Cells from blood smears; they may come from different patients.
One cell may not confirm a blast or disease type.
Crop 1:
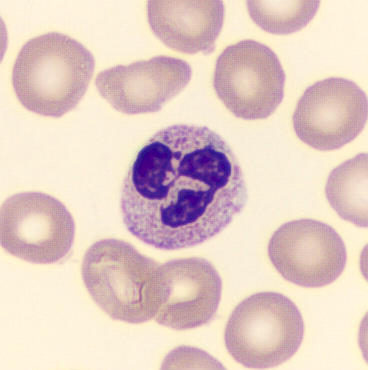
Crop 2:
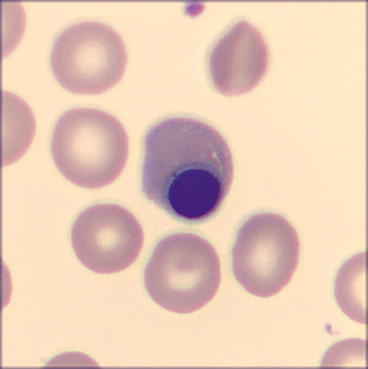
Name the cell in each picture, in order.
Crop 1: neutrophil
Crop 2: erythroblast